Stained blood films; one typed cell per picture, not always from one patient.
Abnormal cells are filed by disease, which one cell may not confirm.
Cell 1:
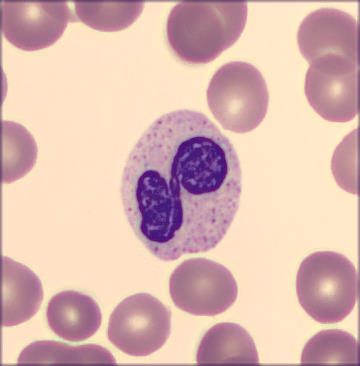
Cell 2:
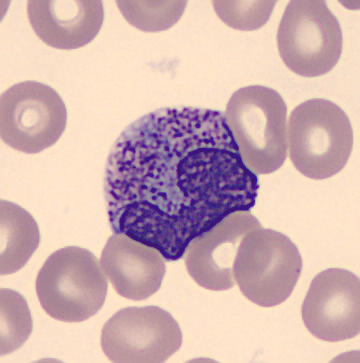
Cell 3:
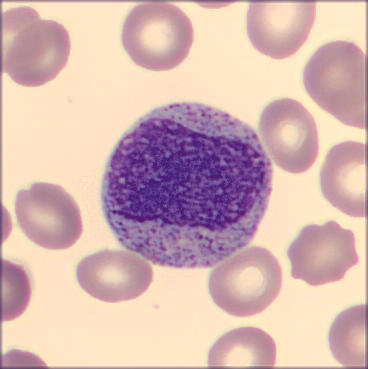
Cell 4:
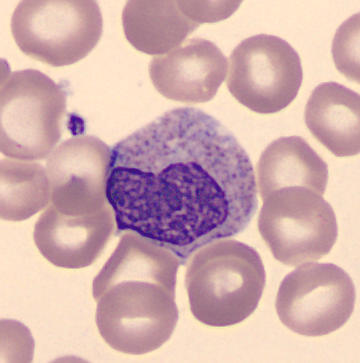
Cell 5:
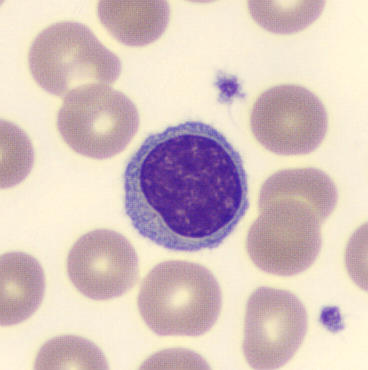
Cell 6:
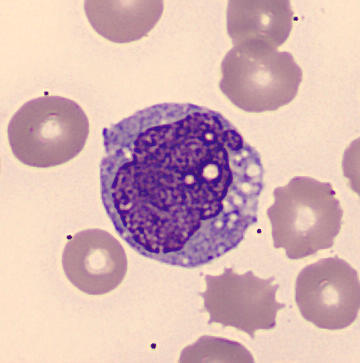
Cell 1: neutrophil
Cell 2: metamyelocyte
Cell 3: myelocyte
Cell 4: metamyelocyte
Cell 5: marginal zone lymphoma cell
Cell 6: monoblast